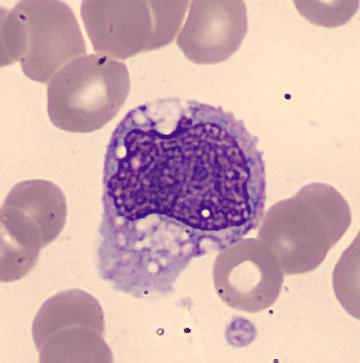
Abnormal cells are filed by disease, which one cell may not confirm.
Peripheral blood smear.
The cell is a monoblast.